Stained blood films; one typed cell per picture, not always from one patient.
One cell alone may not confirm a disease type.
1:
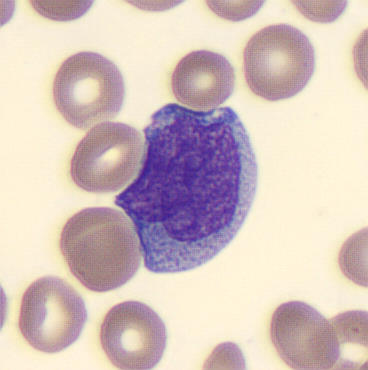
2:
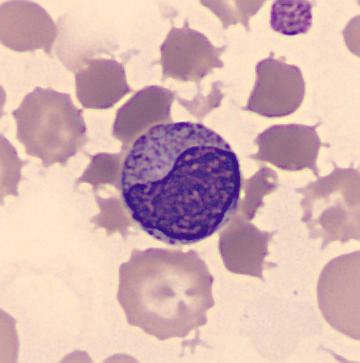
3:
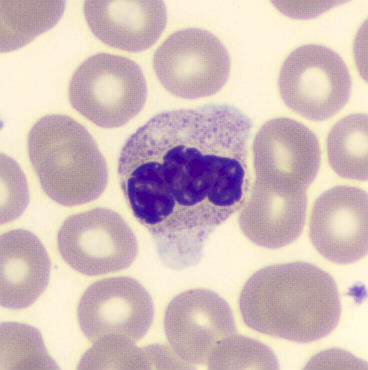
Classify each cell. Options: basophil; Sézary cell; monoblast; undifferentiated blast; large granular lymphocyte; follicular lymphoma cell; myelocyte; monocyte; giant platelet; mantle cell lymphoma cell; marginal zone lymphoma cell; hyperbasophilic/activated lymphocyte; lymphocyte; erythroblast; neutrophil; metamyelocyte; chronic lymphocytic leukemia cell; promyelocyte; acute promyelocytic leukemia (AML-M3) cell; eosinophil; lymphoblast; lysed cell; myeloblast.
1: myeloblast
2: metamyelocyte
3: neutrophil